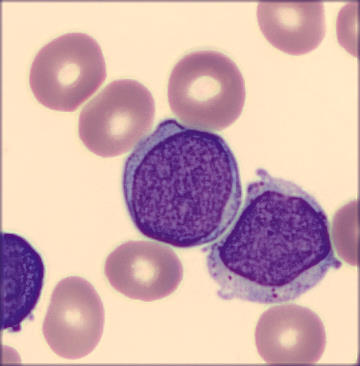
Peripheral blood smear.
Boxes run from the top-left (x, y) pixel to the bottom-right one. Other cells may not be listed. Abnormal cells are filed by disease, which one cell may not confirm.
(121, 119) to (241, 249): lymphoblast
(216, 184) to (325, 293): large granular lymphocyte